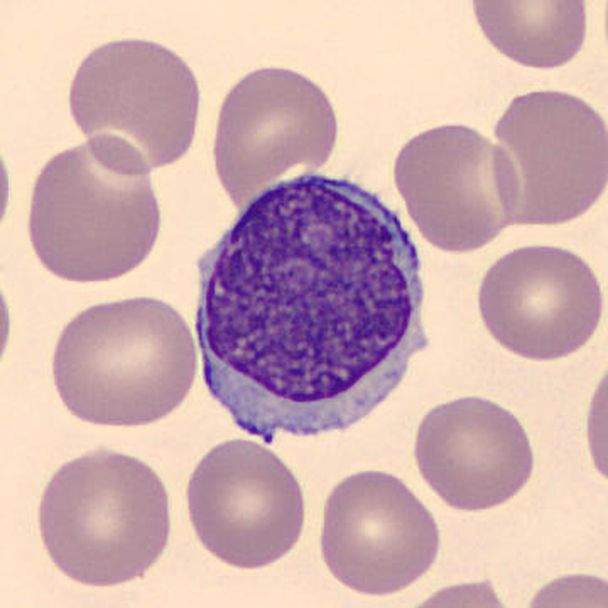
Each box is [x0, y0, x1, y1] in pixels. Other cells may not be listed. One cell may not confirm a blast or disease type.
Peripheral blood smear.
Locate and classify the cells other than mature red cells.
Marginal zone lymphoma cell: [193, 172, 429, 440]